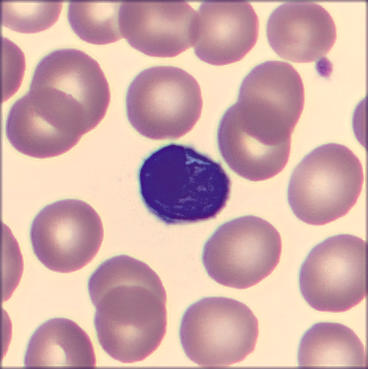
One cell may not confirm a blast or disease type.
Stained blood film.
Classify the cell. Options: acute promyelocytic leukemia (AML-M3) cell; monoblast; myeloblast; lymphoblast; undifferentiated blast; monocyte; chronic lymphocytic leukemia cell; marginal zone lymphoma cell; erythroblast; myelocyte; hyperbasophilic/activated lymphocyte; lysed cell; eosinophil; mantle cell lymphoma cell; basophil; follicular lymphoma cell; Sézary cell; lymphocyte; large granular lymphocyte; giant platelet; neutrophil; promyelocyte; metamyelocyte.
Lymphocyte.